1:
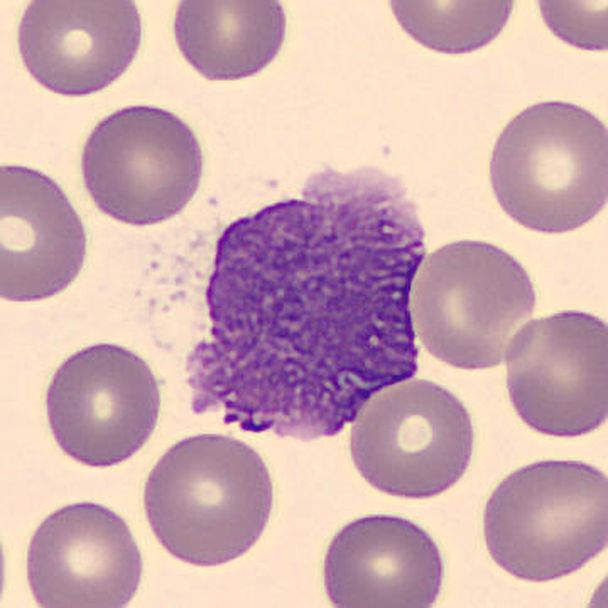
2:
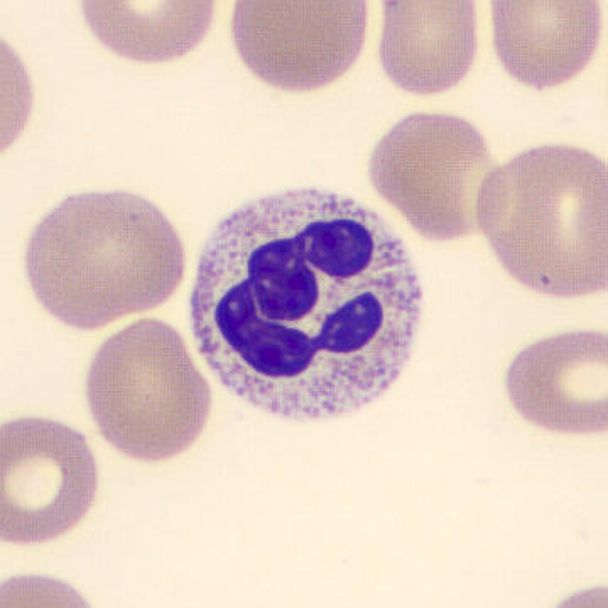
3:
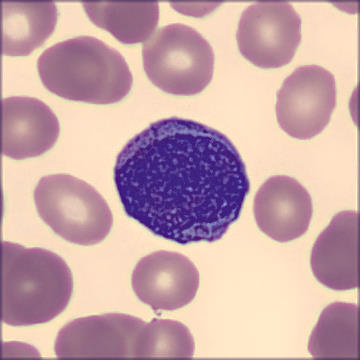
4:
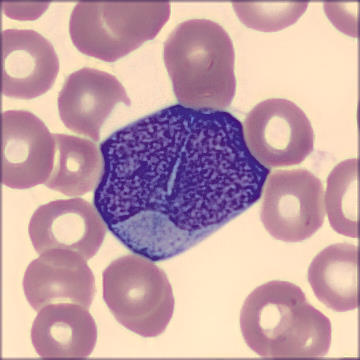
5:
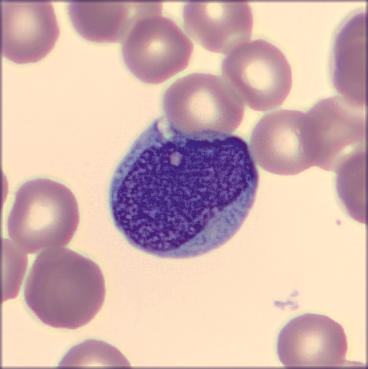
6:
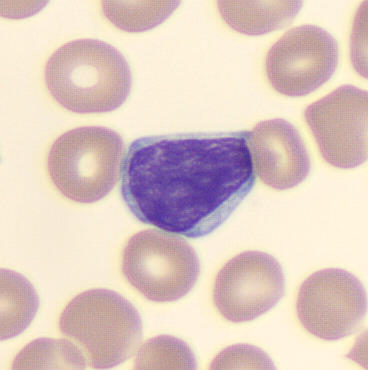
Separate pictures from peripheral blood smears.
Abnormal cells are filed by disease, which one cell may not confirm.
1: lysed cell
2: neutrophil
3: acute promyelocytic leukemia (AML-M3) cell
4: myeloblast
5: lymphoblast
6: chronic lymphocytic leukemia cell